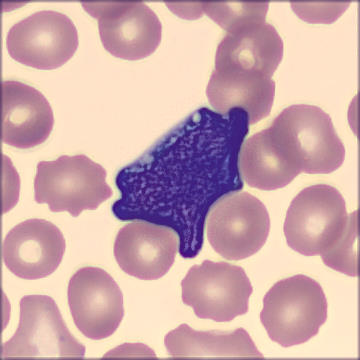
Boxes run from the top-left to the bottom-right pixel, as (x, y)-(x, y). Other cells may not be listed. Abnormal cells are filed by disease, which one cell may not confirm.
Peripheral blood smear.
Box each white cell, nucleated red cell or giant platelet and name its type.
Lymphoblast: (113, 105)-(250, 259)